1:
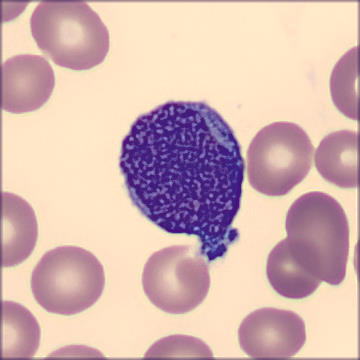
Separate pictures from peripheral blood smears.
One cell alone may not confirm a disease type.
Acute promyelocytic leukemia (AML-M3) cell.
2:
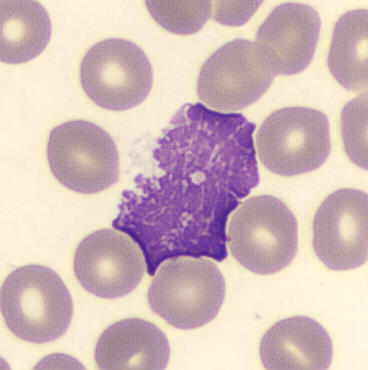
Lysed cell.
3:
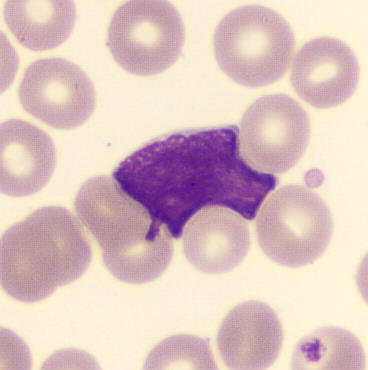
Follicular lymphoma cell.